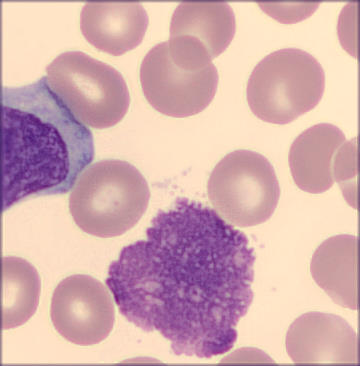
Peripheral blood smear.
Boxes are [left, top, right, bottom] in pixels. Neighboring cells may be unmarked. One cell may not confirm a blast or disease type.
Lysed cell: [105, 197, 256, 359]